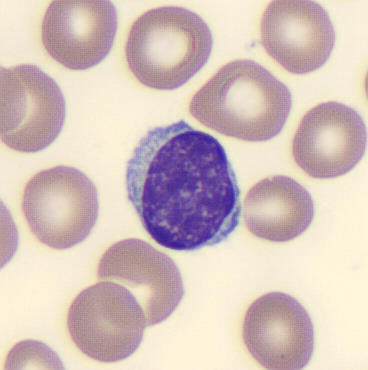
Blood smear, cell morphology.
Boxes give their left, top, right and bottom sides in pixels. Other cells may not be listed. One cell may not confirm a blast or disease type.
left=124, top=120, right=243, bottom=253: chronic lymphocytic leukemia cell